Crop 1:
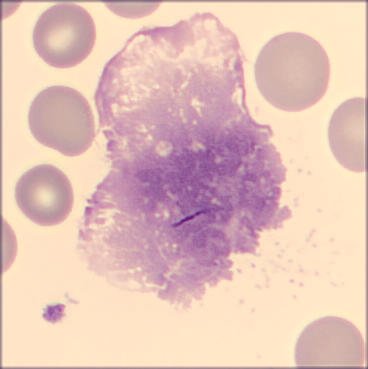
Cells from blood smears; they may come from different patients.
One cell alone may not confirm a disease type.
Lysed cell.
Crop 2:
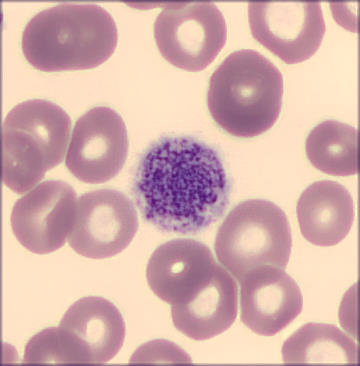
Giant platelet.